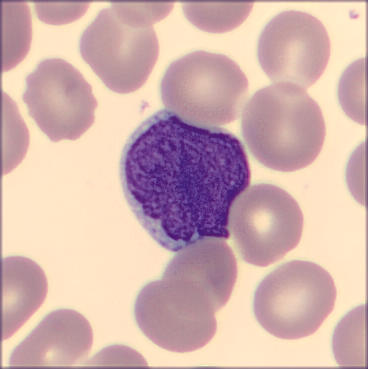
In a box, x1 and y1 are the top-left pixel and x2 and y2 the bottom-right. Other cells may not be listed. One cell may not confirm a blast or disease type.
Peripheral blood smear.
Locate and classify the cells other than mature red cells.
Myeloblast: x1=117 y1=108 x2=250 y2=251